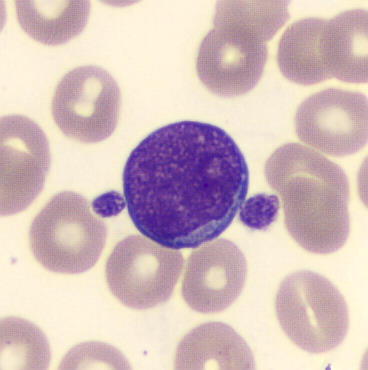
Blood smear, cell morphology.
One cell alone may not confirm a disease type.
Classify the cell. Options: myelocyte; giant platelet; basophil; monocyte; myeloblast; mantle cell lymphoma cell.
Myeloblast.